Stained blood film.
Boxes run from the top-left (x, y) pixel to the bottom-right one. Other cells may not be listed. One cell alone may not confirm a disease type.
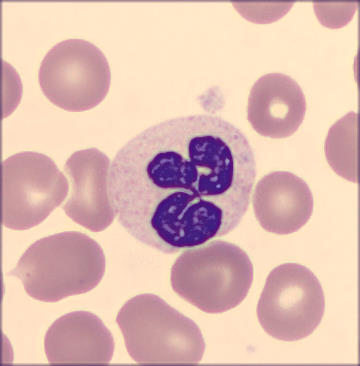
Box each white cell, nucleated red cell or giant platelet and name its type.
Neutrophil: (107, 114) to (257, 256)